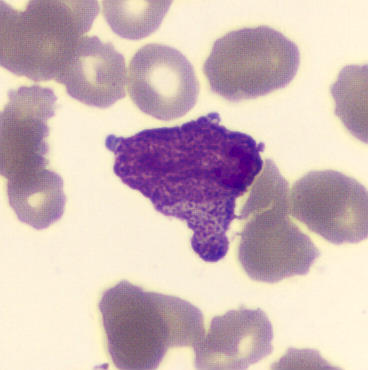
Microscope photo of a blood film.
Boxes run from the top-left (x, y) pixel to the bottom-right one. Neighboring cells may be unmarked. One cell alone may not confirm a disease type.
Acute promyelocytic leukemia (AML-M3) cell: (106, 112) to (268, 263)